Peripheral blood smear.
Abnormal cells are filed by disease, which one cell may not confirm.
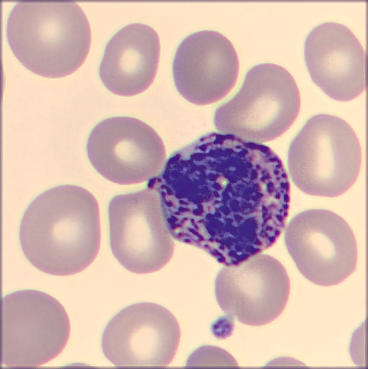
The cell is a basophil.